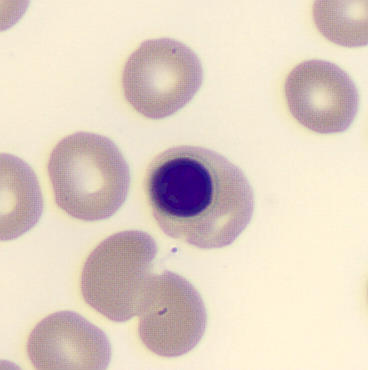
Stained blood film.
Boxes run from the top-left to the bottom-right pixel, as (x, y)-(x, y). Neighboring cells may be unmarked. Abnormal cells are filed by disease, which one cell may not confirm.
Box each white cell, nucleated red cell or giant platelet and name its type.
Erythroblast: (145, 139)-(255, 249)